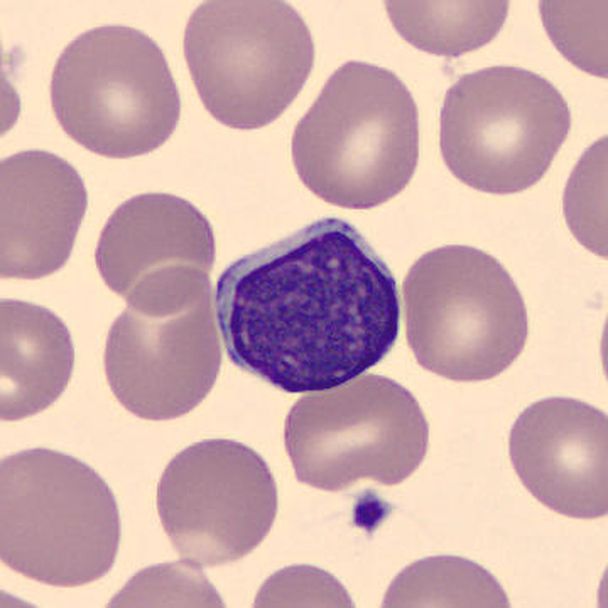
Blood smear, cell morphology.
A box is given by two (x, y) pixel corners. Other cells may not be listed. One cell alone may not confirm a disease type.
(214, 214)-(401, 395): chronic lymphocytic leukemia cell